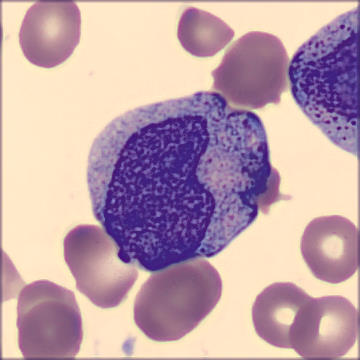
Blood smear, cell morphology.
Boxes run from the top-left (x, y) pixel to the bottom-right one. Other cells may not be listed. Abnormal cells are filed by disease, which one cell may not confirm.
Acute promyelocytic leukemia (AML-M3) cell: (85, 86) to (281, 273)